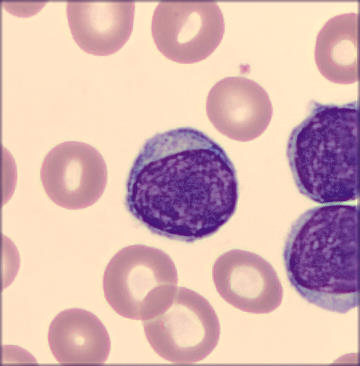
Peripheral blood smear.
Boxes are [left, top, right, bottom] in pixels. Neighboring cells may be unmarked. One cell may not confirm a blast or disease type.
3 cells are marked: chronic lymphocytic leukemia cell (3).
Chronic lymphocytic leukemia cell: [124, 124, 239, 244]
Chronic lymphocytic leukemia cell: [279, 203, 359, 313]
Chronic lymphocytic leukemia cell: [284, 98, 358, 204]